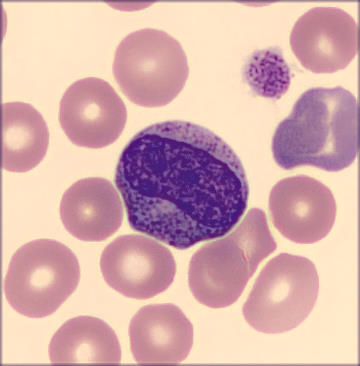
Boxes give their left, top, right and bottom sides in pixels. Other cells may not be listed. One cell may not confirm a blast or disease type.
Stained blood film.
left=113, top=118, right=250, bottom=249: metamyelocyte